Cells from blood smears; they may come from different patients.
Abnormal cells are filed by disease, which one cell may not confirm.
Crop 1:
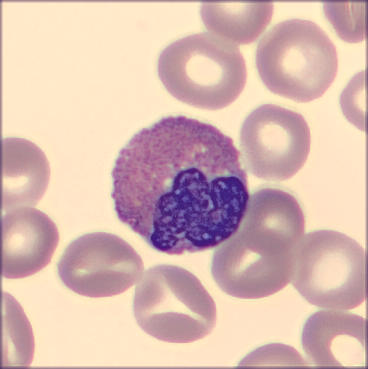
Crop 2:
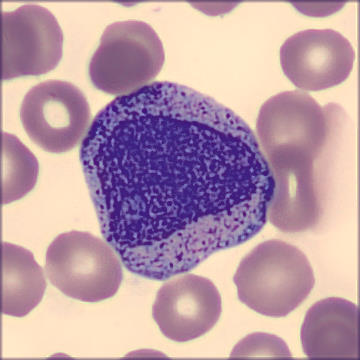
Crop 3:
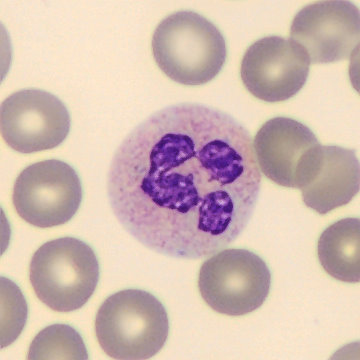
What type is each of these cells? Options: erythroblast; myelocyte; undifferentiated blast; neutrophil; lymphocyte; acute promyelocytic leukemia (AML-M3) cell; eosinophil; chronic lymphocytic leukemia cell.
Crop 1: eosinophil
Crop 2: acute promyelocytic leukemia (AML-M3) cell
Crop 3: neutrophil